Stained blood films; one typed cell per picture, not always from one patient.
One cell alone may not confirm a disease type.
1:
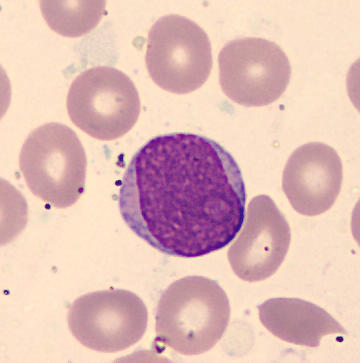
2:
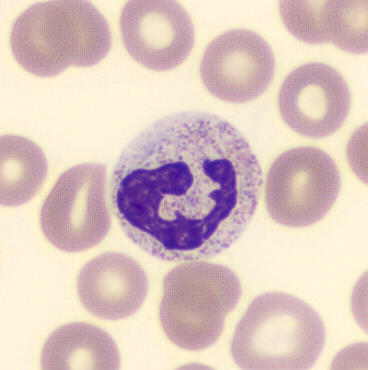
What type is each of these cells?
1: myeloblast
2: neutrophil